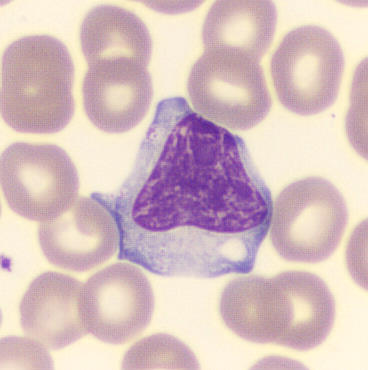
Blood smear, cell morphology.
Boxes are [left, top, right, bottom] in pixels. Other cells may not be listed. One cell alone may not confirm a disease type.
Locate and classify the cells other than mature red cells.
Hyperbasophilic/activated lymphocyte: [106, 95, 276, 279]